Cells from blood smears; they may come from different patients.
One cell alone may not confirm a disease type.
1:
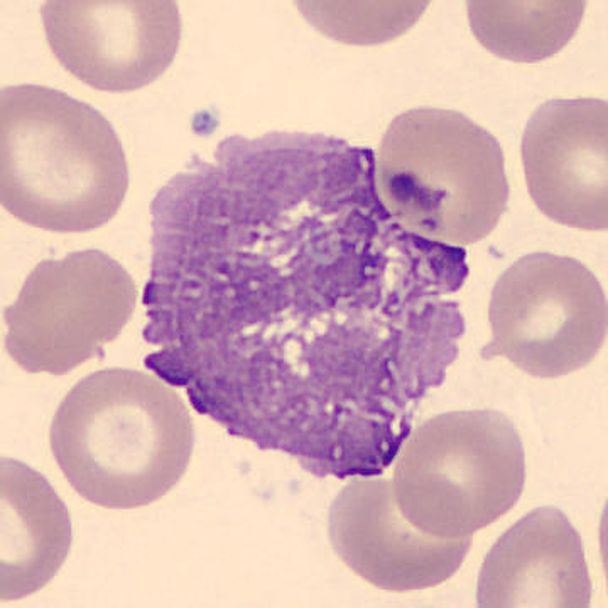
Lysed cell.
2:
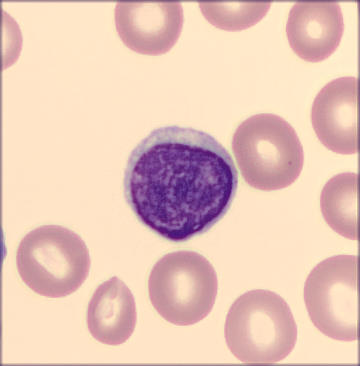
Chronic lymphocytic leukemia cell.
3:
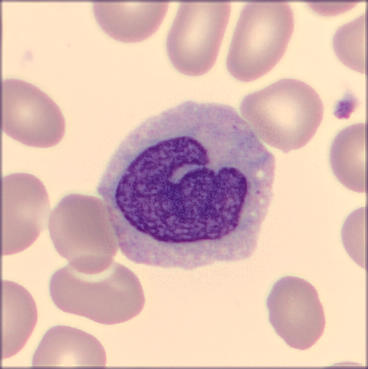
Monocyte.